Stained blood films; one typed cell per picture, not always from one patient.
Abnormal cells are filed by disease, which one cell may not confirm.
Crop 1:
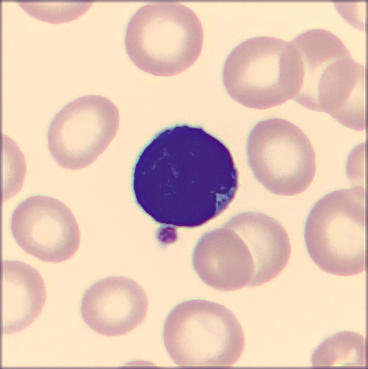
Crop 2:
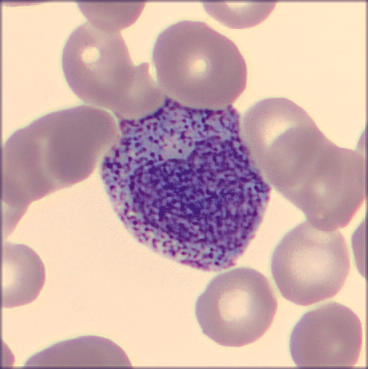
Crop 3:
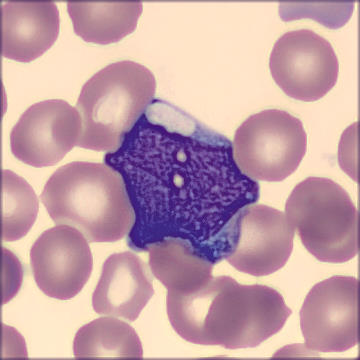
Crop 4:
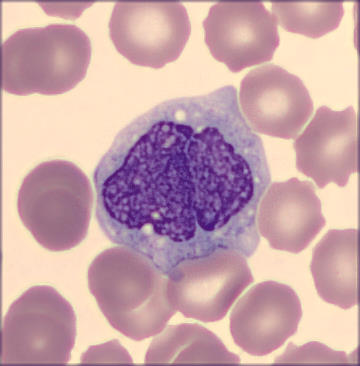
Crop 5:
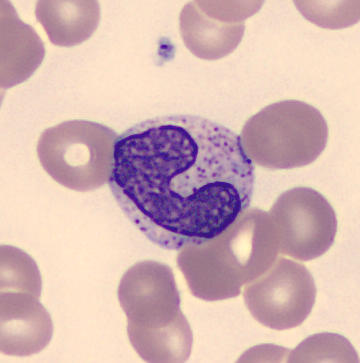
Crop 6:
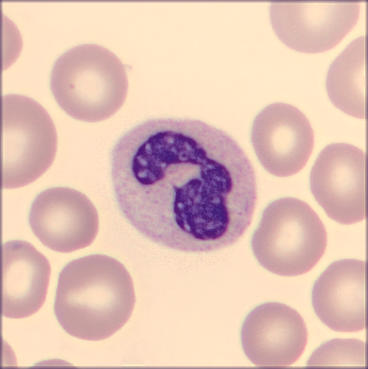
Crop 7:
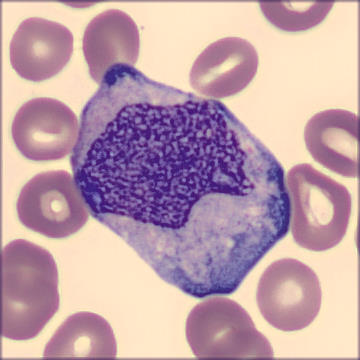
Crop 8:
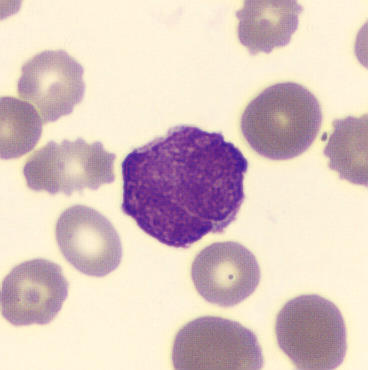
Crop 1: Sézary cell
Crop 2: myelocyte
Crop 3: lymphoblast
Crop 4: monocyte
Crop 5: metamyelocyte
Crop 6: neutrophil
Crop 7: acute promyelocytic leukemia (AML-M3) cell
Crop 8: acute promyelocytic leukemia (AML-M3) cell